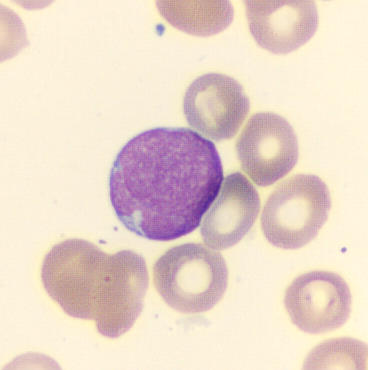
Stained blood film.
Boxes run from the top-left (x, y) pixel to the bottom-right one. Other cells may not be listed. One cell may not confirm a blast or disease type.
Lymphoblast: (107, 124) to (223, 243)